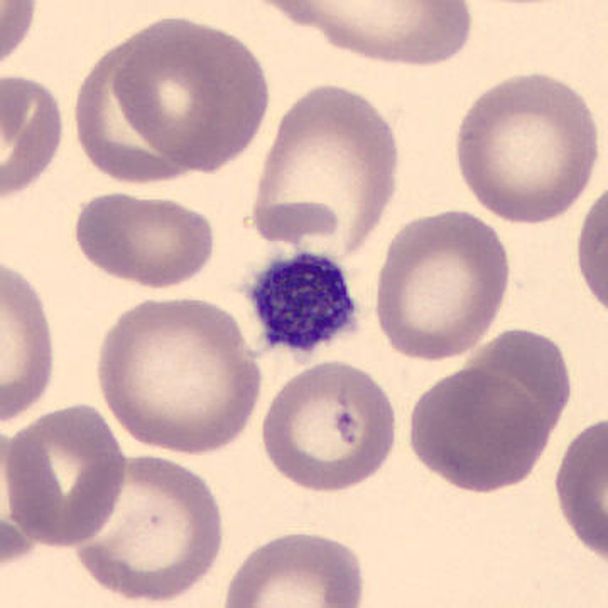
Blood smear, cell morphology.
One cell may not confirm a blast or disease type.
Giant platelet.